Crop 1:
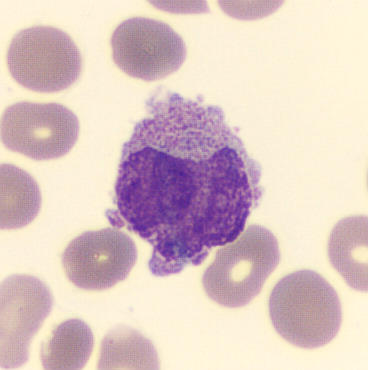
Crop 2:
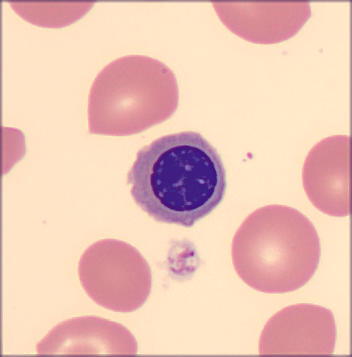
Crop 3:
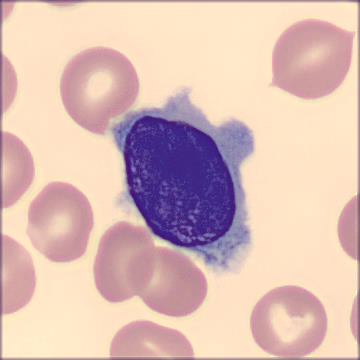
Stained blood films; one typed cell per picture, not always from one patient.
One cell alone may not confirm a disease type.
Crop 1: acute promyelocytic leukemia (AML-M3) cell
Crop 2: erythroblast
Crop 3: Sézary cell